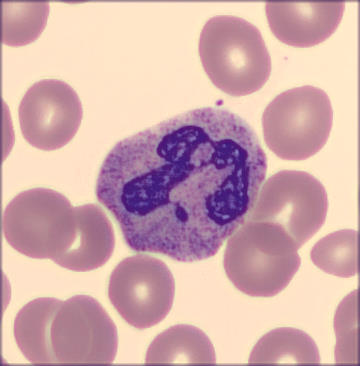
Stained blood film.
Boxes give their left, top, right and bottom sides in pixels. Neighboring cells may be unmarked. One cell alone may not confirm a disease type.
left=95, top=106, right=268, bottom=263: neutrophil